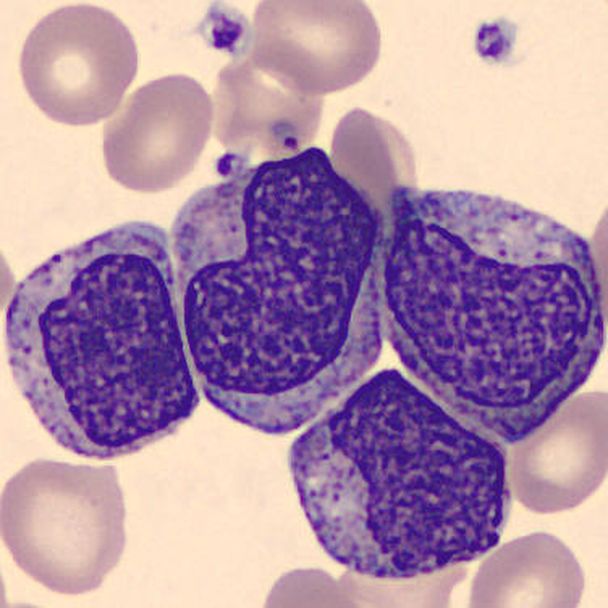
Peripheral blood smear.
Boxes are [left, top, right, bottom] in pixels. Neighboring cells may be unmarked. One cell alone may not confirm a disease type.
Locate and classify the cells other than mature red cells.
Metamyelocyte: [2, 220, 201, 462]
Metamyelocyte: [171, 145, 390, 436]
Metamyelocyte: [289, 367, 513, 592]
Metamyelocyte: [376, 191, 606, 443]
4 cells are marked: metamyelocyte (4).